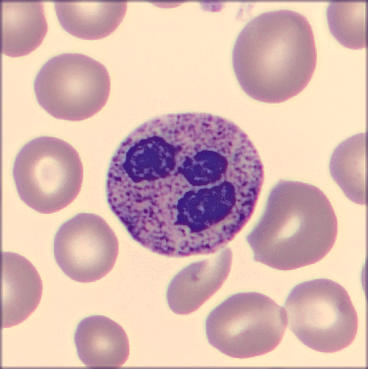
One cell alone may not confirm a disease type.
Stained blood film.
The cell is a neutrophil.